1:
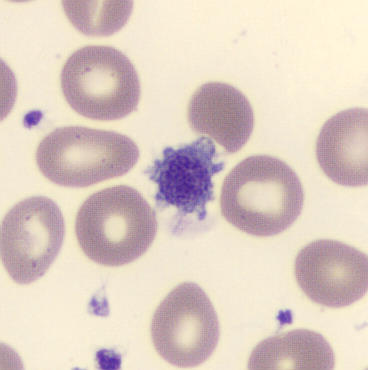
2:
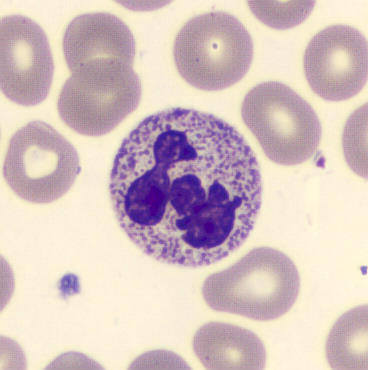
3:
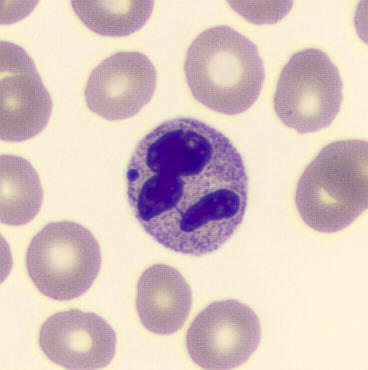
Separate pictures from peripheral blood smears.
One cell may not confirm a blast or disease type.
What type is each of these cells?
1: giant platelet
2: neutrophil
3: neutrophil